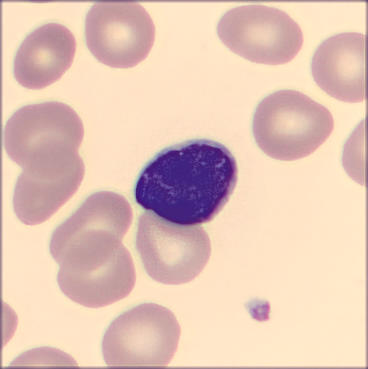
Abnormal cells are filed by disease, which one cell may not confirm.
Peripheral blood smear.
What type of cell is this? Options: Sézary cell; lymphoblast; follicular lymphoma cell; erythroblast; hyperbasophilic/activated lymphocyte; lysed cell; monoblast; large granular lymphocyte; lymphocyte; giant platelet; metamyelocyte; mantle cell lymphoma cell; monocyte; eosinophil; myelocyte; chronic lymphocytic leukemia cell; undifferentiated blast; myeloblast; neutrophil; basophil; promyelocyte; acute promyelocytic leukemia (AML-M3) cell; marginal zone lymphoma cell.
Chronic lymphocytic leukemia cell.